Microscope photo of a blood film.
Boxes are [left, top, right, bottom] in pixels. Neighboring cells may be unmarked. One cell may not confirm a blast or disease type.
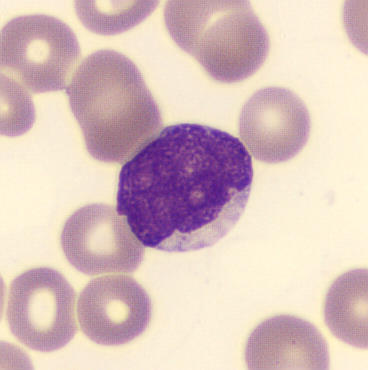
Undifferentiated blast: [115, 120, 257, 256]